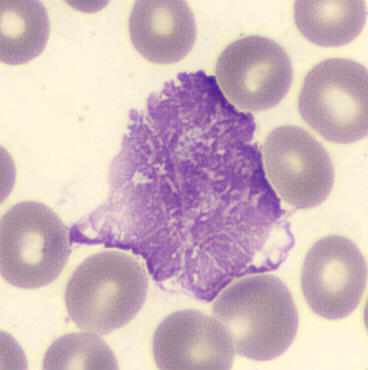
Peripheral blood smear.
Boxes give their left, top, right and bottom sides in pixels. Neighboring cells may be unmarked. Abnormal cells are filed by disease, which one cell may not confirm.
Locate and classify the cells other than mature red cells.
Lysed cell: left=97, top=67, right=290, bottom=304